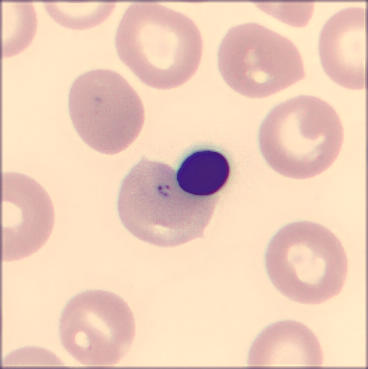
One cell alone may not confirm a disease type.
Blood smear, cell morphology.
The cell is an erythroblast.